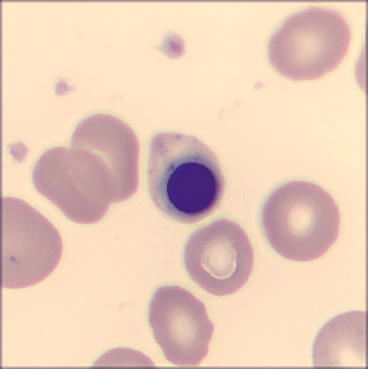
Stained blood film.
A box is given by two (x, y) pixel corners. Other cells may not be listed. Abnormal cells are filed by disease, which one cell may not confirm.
(144, 129)-(223, 222): erythroblast